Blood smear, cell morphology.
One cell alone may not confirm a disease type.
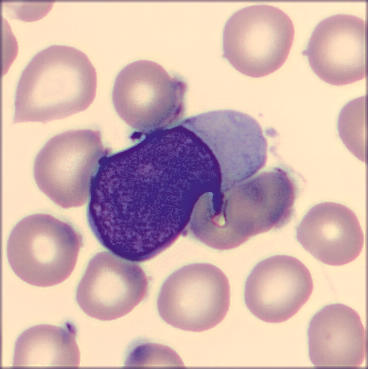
Classified as a Sézary cell.